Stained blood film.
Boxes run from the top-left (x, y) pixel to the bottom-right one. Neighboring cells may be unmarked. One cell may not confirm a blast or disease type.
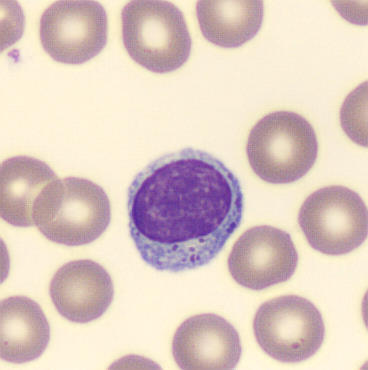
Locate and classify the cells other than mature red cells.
Large granular lymphocyte: (124, 143) to (245, 275)